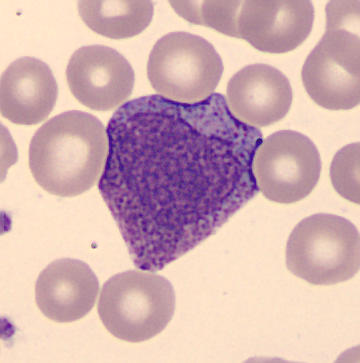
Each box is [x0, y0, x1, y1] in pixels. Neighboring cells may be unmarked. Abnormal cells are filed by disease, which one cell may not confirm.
Blood smear, cell morphology.
[95, 87, 263, 272]: promyelocyte